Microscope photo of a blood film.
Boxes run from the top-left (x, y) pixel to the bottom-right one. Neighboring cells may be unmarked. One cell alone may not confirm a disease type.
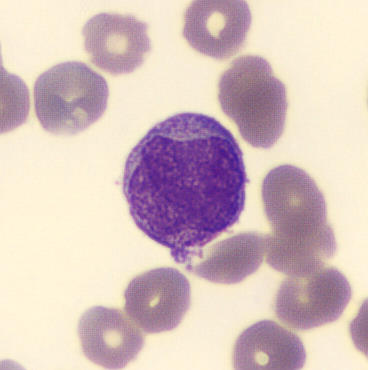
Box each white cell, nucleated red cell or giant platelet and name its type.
Acute promyelocytic leukemia (AML-M3) cell: (121, 108) to (248, 259)